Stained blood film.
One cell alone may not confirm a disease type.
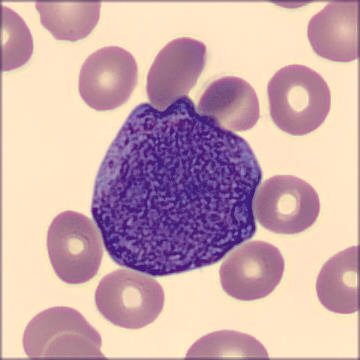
This is an acute promyelocytic leukemia (AML-M3) cell.